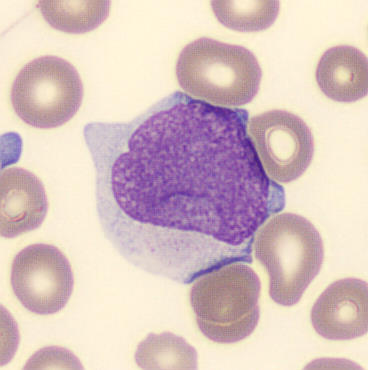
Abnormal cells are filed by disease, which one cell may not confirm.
Peripheral blood smear.
This is a myeloblast.